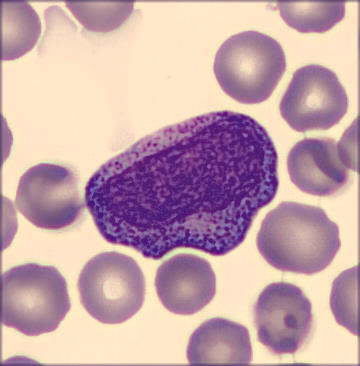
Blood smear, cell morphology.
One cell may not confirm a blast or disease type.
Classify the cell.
Promyelocyte.